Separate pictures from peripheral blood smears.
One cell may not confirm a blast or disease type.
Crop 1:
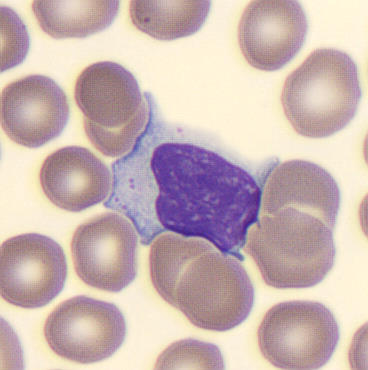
Large granular lymphocyte.
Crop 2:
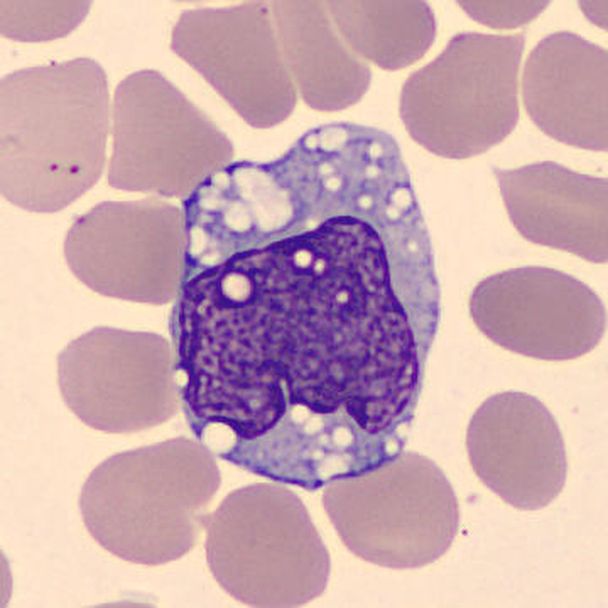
Monocyte.
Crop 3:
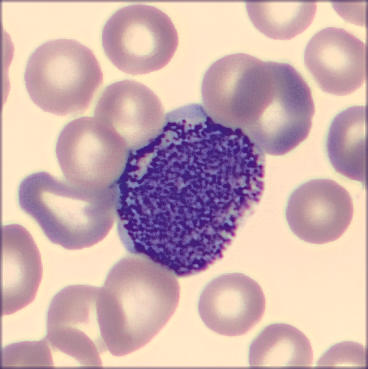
Myelocyte.
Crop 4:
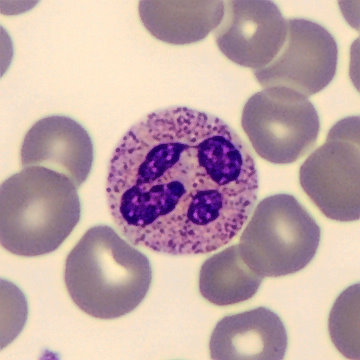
Neutrophil.
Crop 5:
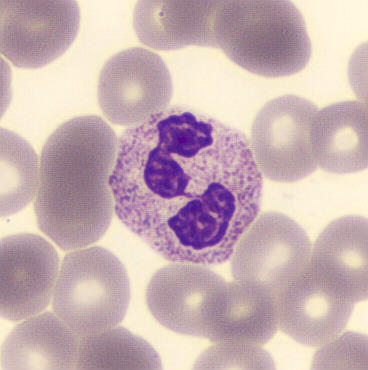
Neutrophil.
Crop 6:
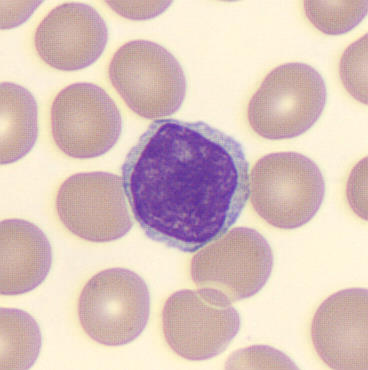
Mantle cell lymphoma cell.